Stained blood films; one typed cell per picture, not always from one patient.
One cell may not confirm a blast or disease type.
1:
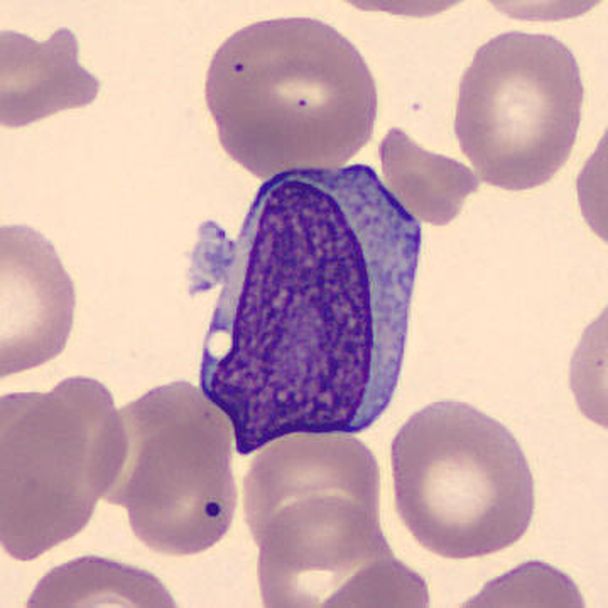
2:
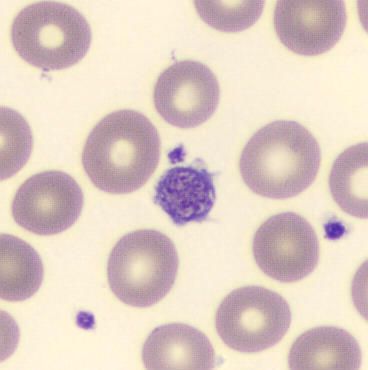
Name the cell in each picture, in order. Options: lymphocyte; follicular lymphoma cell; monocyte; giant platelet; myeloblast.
1: myeloblast
2: giant platelet